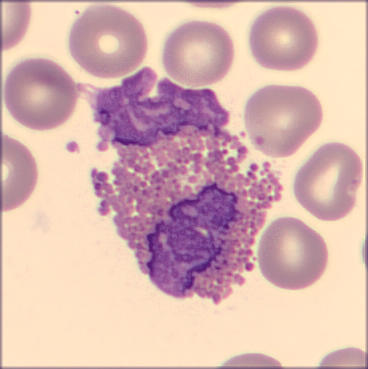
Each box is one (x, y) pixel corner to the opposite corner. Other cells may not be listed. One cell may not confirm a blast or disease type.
Microscope photo of a blood film.
Eosinophil: (89, 61) to (275, 309)